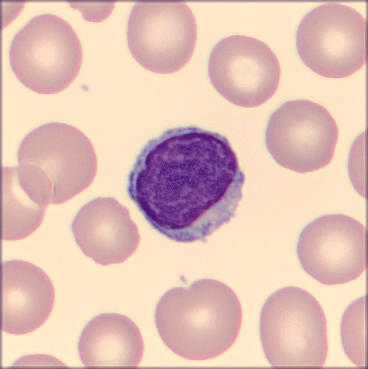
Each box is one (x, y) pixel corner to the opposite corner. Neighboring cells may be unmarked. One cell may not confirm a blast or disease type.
Stained blood film.
(127, 124) to (244, 243): lymphocyte